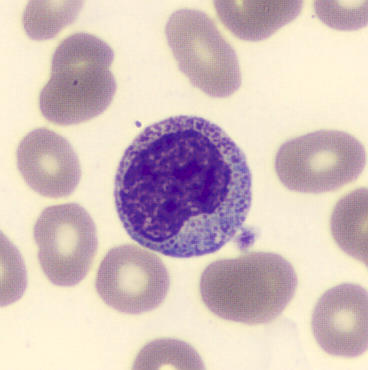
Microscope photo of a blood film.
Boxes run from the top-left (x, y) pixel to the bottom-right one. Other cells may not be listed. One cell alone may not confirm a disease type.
Myelocyte: (110, 113) to (255, 261)